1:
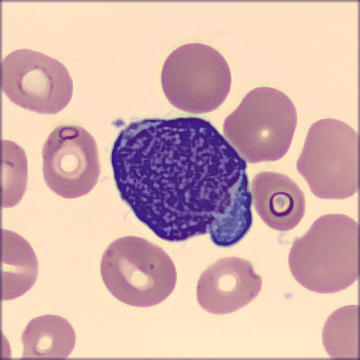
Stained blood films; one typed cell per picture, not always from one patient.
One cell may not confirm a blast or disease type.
Lymphoblast.
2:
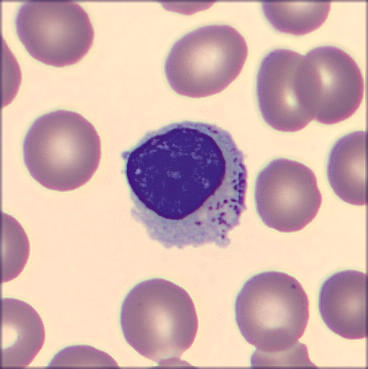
Large granular lymphocyte.
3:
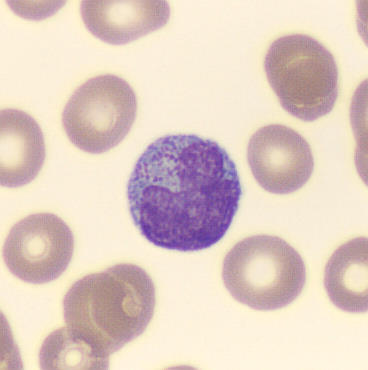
Large granular lymphocyte.
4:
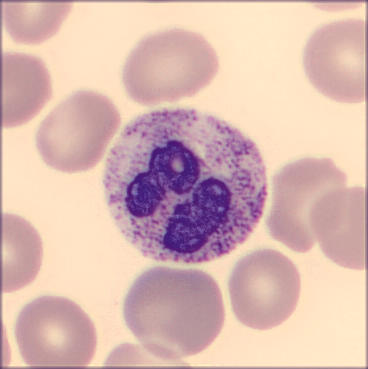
Neutrophil.